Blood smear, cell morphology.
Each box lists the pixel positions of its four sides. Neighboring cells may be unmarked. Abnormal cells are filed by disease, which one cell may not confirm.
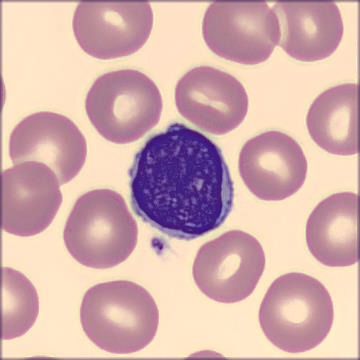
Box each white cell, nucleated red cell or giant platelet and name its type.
Chronic lymphocytic leukemia cell: left=127, top=121, right=235, bottom=241